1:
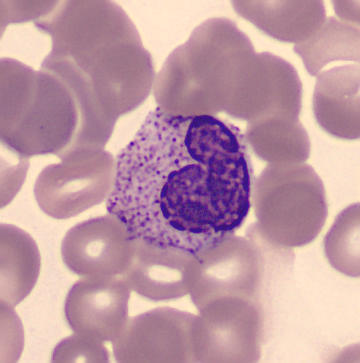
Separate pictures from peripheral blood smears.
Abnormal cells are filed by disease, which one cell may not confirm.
Metamyelocyte.
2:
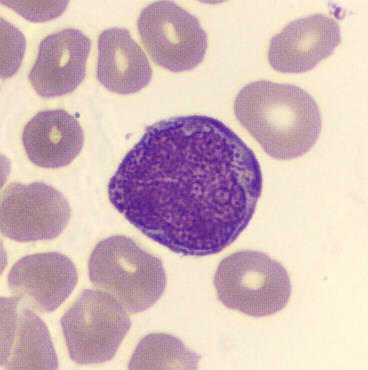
Acute promyelocytic leukemia (AML-M3) cell.